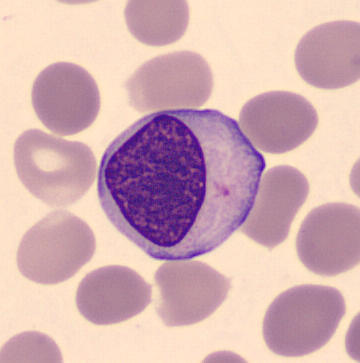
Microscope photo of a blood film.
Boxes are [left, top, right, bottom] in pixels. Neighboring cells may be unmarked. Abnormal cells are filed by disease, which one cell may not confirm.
[95, 107, 262, 263]: hyperbasophilic/activated lymphocyte